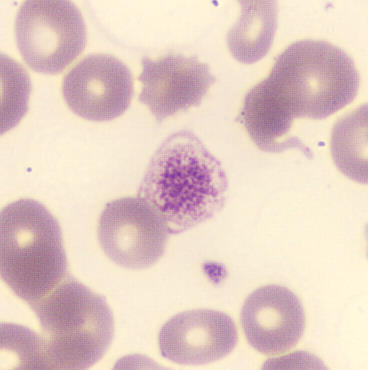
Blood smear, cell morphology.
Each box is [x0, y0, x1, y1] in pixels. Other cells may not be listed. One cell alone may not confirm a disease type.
Giant platelet: [136, 126, 230, 235]